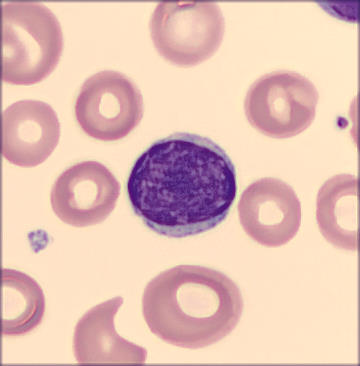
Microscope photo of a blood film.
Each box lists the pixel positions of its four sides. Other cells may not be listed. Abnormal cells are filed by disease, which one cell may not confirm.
Chronic lymphocytic leukemia cell: left=125, top=131, right=238, bottom=240
Chronic lymphocytic leukemia cell: left=305, top=1, right=359, bottom=24